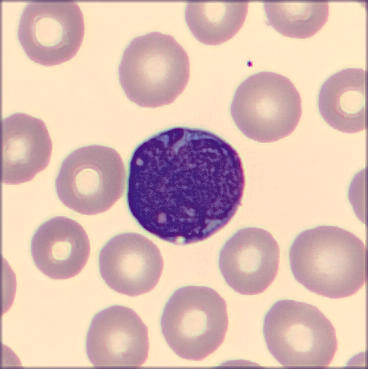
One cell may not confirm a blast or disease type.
Peripheral blood smear.
Lymphoblast.